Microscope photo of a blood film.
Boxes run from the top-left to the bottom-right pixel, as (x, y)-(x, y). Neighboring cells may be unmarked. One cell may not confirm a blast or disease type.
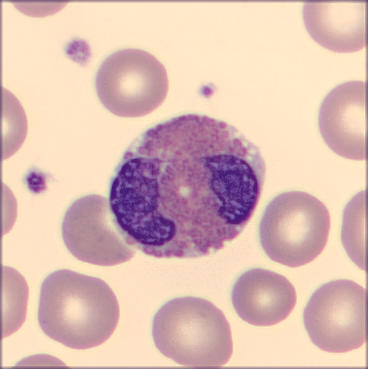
(106, 113)-(266, 261): eosinophil